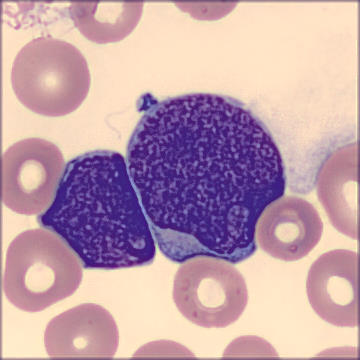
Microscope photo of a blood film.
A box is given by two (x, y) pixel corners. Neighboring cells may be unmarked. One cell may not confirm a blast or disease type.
(40, 149)-(155, 271): undifferentiated blast
(125, 88)-(287, 267): undifferentiated blast